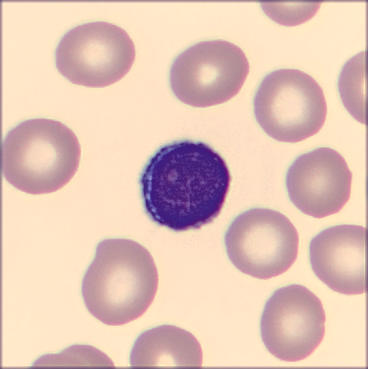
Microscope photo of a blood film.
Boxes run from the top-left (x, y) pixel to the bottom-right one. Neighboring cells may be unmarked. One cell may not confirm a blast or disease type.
(136, 135) to (231, 232): chronic lymphocytic leukemia cell